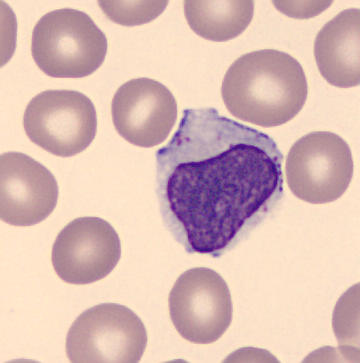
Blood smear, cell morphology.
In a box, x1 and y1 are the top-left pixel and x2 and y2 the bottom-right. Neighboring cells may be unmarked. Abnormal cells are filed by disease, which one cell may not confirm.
Large granular lymphocyte: x1=154 y1=106 x2=285 y2=257